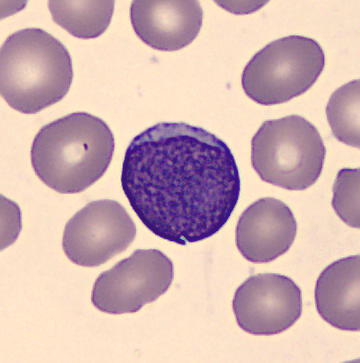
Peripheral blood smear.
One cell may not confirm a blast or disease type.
Undifferentiated blast.